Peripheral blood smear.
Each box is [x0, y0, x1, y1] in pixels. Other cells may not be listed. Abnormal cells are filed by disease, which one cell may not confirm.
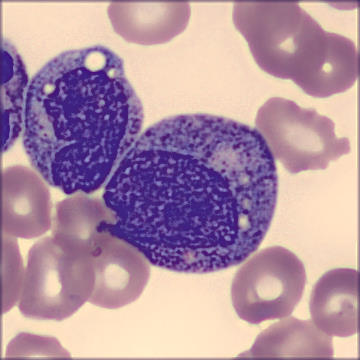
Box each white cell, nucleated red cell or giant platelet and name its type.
Metamyelocyte: [18, 19, 125, 187]
Promyelocyte: [103, 109, 280, 276]